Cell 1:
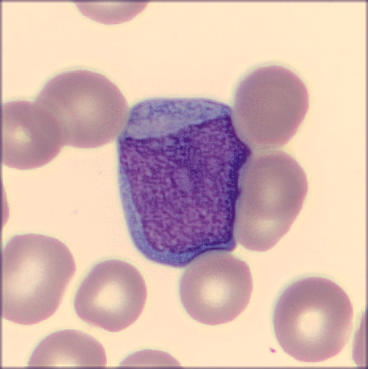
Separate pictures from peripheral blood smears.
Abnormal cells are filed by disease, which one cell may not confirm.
Myeloblast.
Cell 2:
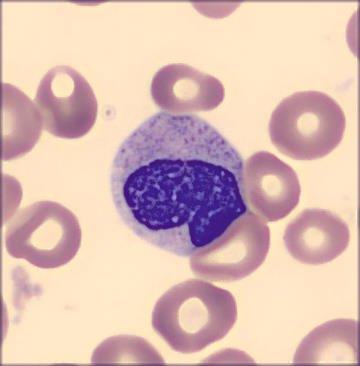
Metamyelocyte.
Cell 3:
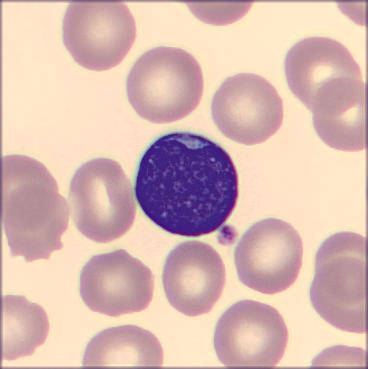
Lymphoblast.
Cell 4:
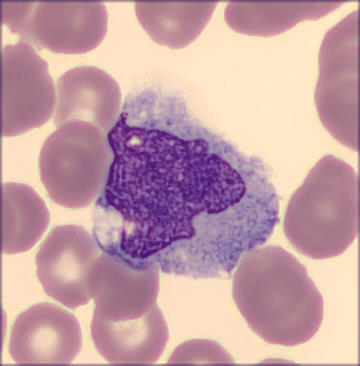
Monocyte.
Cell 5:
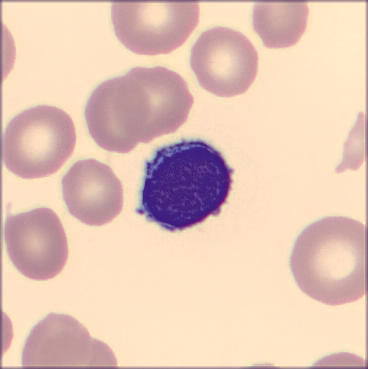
Chronic lymphocytic leukemia cell.
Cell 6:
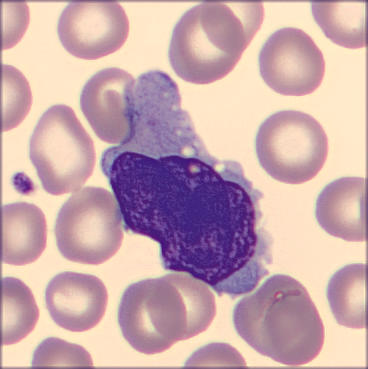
Sézary cell.
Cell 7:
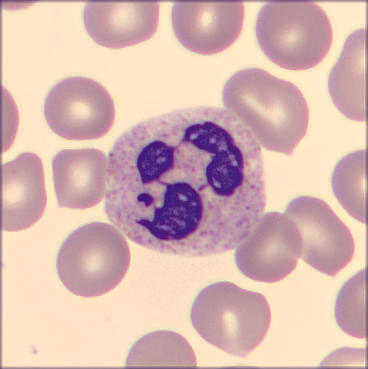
Neutrophil.
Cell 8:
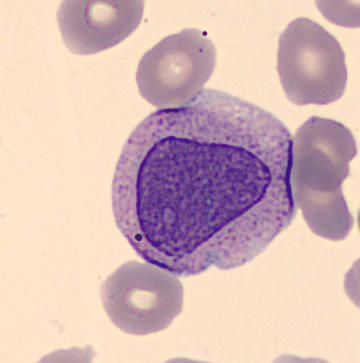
Acute promyelocytic leukemia (AML-M3) cell.